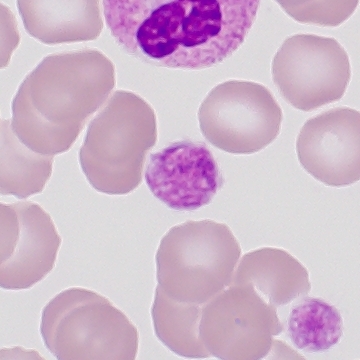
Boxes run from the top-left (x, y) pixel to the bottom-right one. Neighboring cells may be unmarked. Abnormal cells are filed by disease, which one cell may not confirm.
Stained blood film.
Giant platelet: (143, 138) to (224, 210)
Giant platelet: (288, 280) to (347, 349)